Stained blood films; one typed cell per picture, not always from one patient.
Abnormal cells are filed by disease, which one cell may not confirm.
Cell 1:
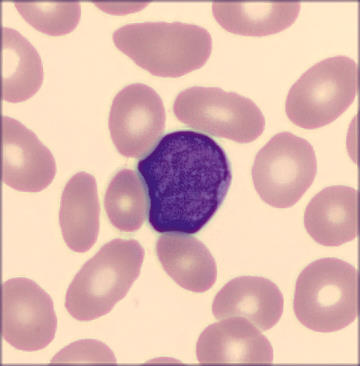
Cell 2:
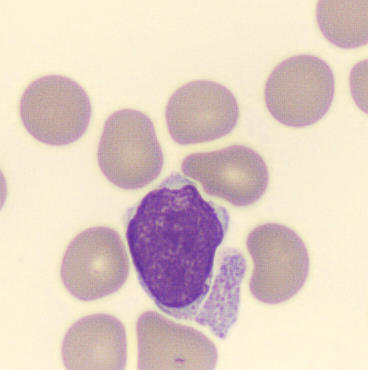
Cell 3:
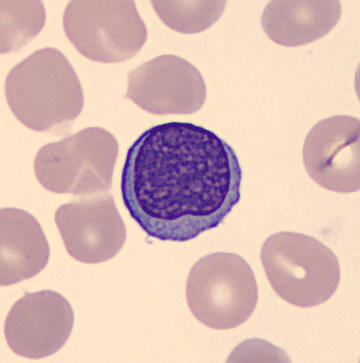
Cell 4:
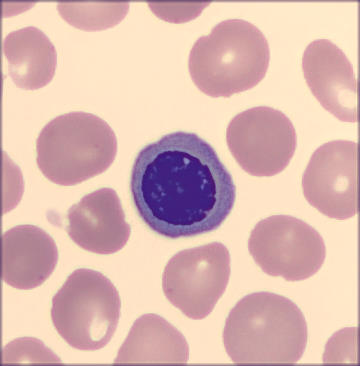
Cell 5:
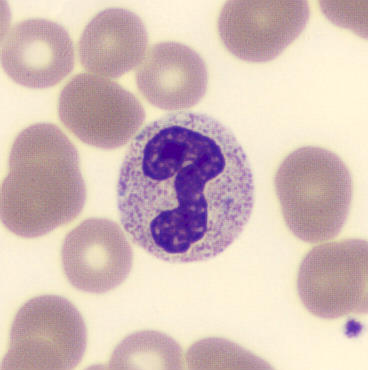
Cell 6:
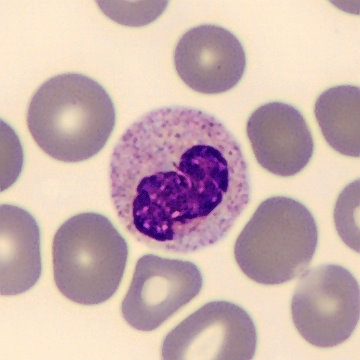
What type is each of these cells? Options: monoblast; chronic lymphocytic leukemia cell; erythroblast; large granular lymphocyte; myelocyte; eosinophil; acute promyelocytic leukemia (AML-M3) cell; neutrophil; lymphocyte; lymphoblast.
Cell 1: lymphoblast
Cell 2: large granular lymphocyte
Cell 3: lymphocyte
Cell 4: erythroblast
Cell 5: neutrophil
Cell 6: neutrophil